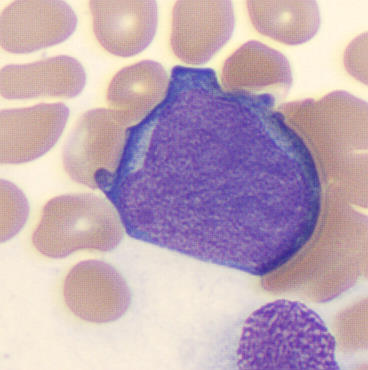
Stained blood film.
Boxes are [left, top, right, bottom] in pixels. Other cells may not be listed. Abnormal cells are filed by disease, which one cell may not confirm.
Myeloblast: [97, 64, 324, 279]